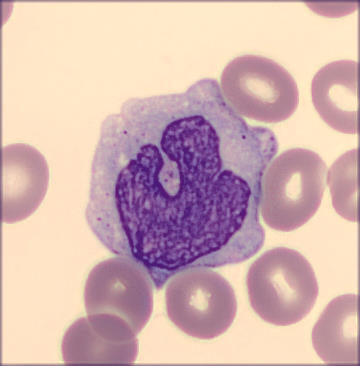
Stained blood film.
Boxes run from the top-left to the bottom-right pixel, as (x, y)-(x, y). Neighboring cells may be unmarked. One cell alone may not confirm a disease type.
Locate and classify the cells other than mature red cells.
Monocyte: (84, 78)-(270, 292)